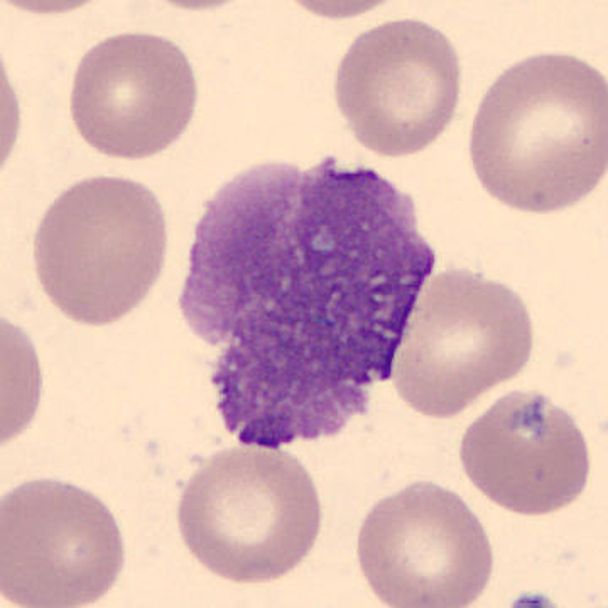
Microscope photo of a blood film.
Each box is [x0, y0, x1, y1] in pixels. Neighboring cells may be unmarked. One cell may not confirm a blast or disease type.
[179, 160, 434, 446]: lysed cell